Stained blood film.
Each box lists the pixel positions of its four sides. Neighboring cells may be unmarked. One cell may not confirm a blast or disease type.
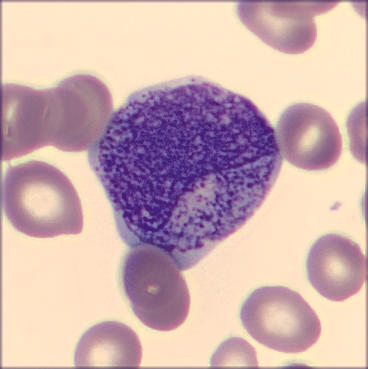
left=88, top=75, right=281, bottom=270: myelocyte